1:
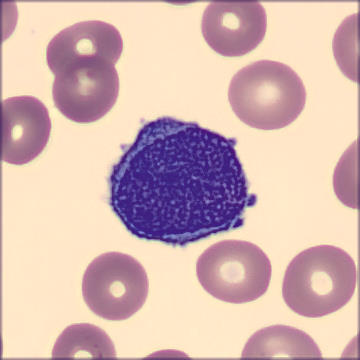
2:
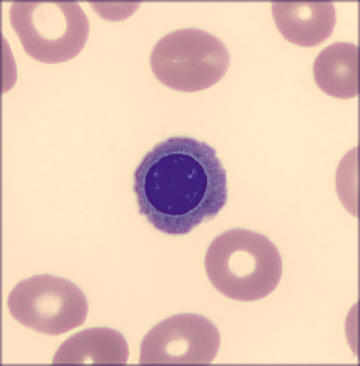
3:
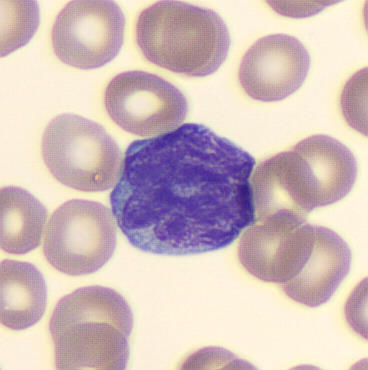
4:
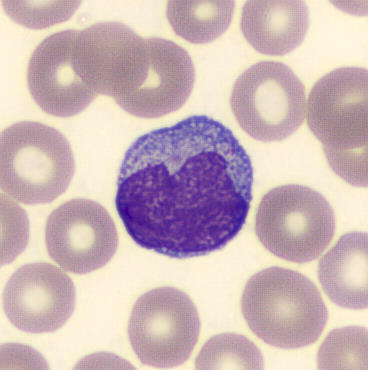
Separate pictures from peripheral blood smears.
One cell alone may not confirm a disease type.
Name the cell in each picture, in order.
1: acute promyelocytic leukemia (AML-M3) cell
2: erythroblast
3: mantle cell lymphoma cell
4: hyperbasophilic/activated lymphocyte